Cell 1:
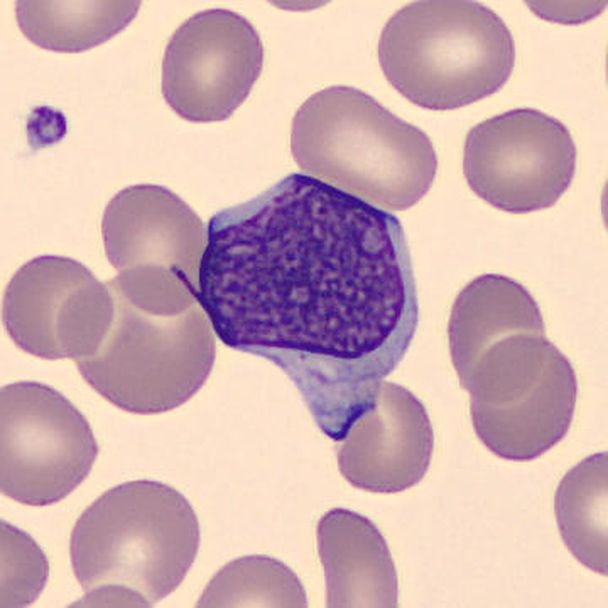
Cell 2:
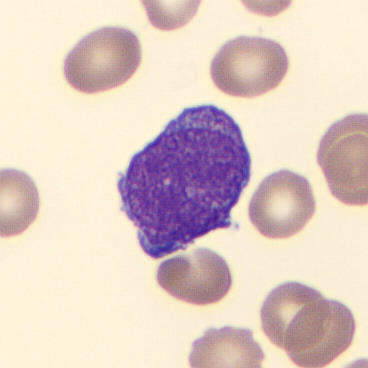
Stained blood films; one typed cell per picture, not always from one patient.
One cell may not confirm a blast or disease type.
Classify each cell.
Cell 1: myeloblast
Cell 2: acute promyelocytic leukemia (AML-M3) cell